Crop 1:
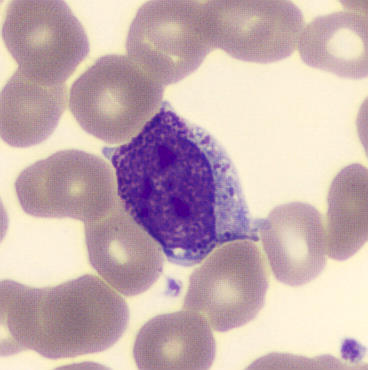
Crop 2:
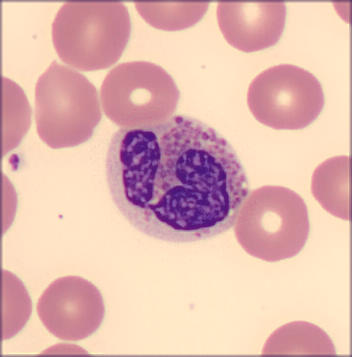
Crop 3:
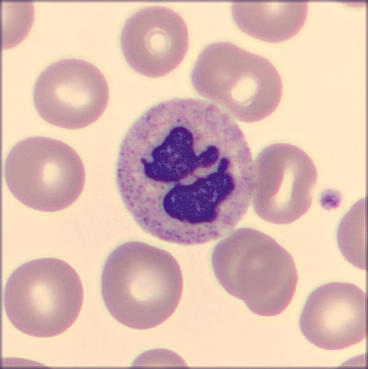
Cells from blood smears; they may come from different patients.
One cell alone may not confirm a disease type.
Crop 1: myelocyte
Crop 2: eosinophil
Crop 3: neutrophil